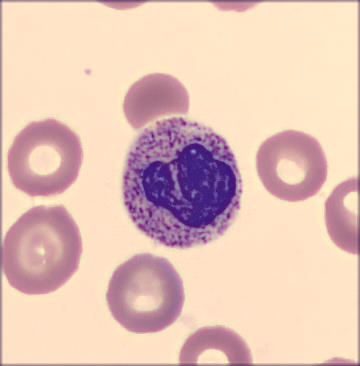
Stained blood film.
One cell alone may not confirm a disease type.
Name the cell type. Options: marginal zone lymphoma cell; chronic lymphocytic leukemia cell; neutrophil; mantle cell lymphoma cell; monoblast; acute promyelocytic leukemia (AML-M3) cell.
The cell is a neutrophil.